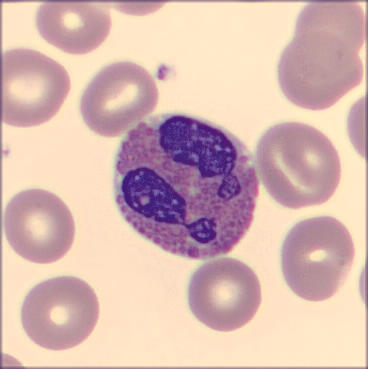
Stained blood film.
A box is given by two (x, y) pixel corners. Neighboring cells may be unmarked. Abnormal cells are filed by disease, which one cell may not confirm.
(110, 112)-(260, 261): eosinophil